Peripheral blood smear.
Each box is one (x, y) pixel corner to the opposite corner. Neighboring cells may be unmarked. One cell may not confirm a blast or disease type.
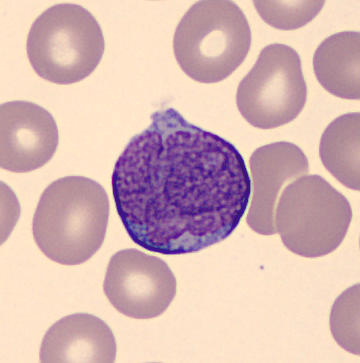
(108, 109) to (250, 257): lymphoblast